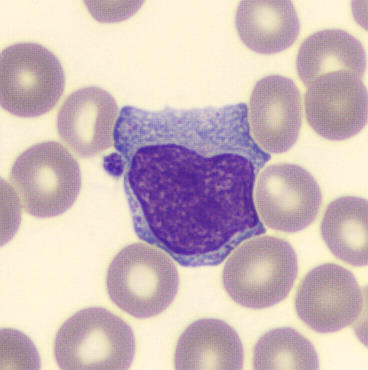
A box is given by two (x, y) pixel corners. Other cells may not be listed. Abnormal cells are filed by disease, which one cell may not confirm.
Peripheral blood smear.
Hyperbasophilic/activated lymphocyte: (108, 102)-(273, 269)